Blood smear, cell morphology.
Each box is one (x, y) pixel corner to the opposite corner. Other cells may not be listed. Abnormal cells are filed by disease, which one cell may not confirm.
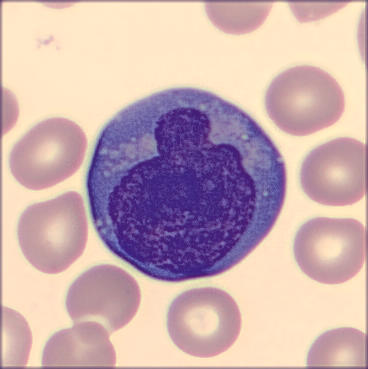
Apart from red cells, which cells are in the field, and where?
Hyperbasophilic/activated lymphocyte: (84, 84) to (288, 283)